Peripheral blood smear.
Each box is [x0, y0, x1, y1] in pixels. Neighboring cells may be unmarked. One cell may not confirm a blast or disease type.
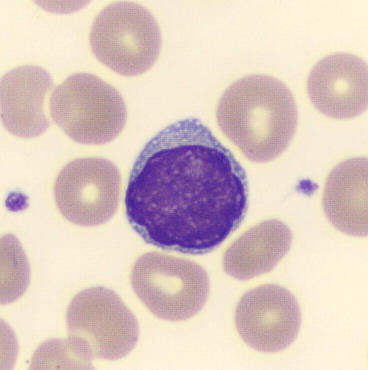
Marginal zone lymphoma cell: [123, 117, 250, 257]